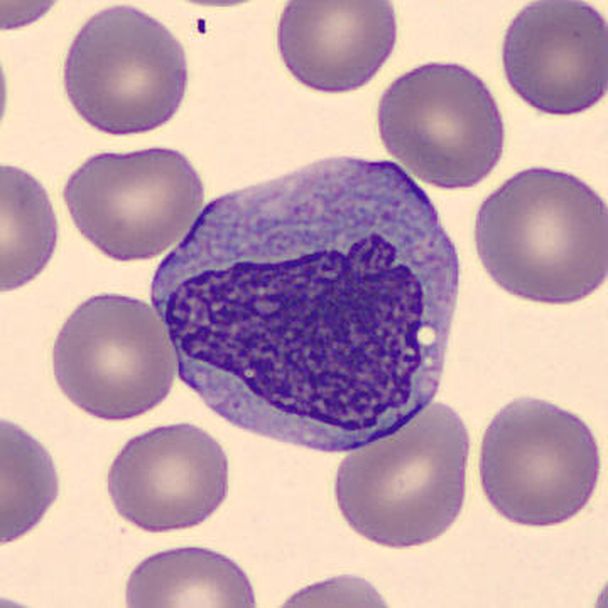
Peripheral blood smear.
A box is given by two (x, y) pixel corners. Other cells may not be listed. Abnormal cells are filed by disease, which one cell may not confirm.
Monocyte: (147, 154)-(466, 457)